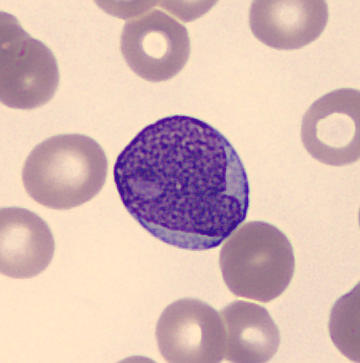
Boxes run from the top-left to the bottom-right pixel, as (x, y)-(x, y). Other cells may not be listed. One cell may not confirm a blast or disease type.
Blood smear, cell morphology.
Myeloblast: (111, 113)-(251, 253)